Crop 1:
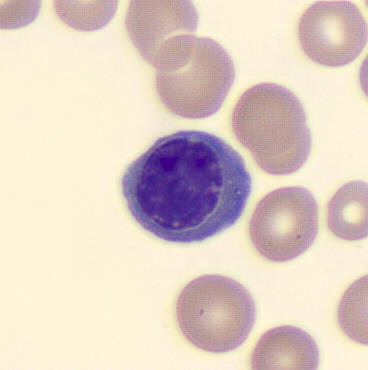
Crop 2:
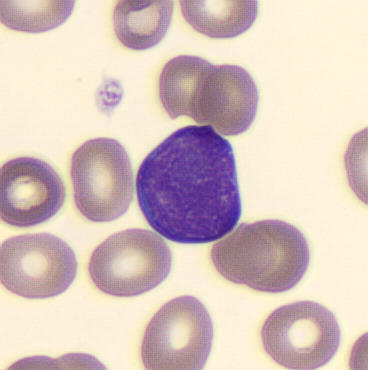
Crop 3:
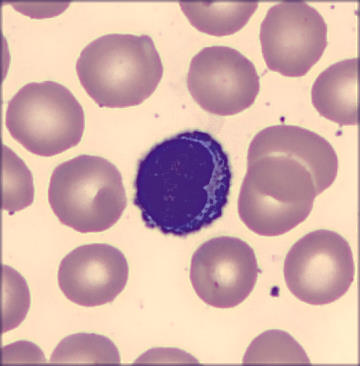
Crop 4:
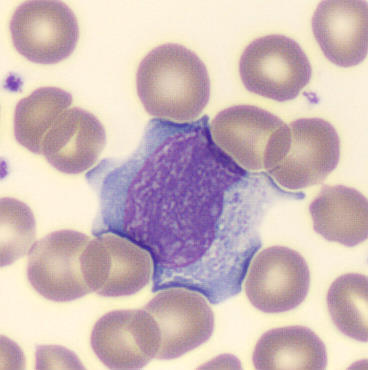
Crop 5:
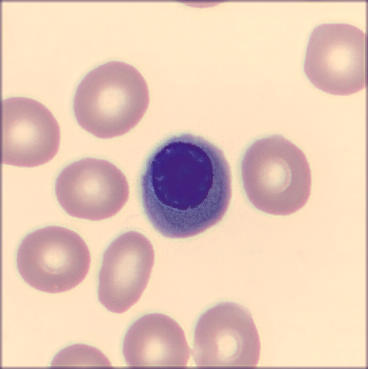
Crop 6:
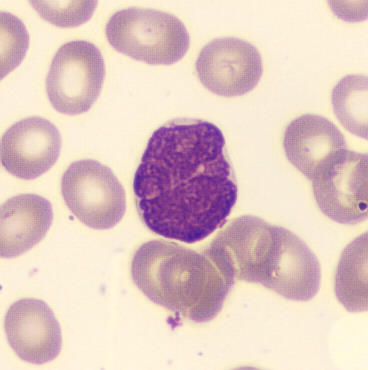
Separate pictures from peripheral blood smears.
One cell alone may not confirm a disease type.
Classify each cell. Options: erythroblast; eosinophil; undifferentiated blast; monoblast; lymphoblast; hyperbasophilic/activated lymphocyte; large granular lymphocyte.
Crop 1: erythroblast
Crop 2: lymphoblast
Crop 3: large granular lymphocyte
Crop 4: hyperbasophilic/activated lymphocyte
Crop 5: erythroblast
Crop 6: lymphoblast